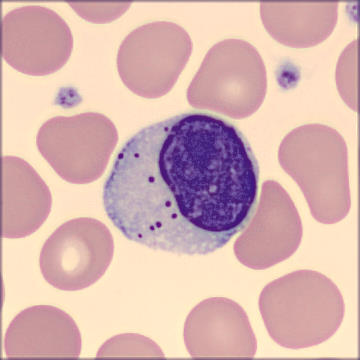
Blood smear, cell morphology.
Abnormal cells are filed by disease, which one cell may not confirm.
Large granular lymphocyte.